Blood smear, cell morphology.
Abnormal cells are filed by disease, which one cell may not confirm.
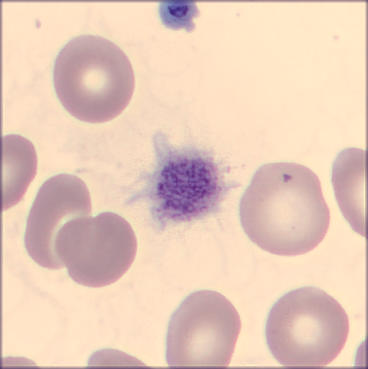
Giant platelet.